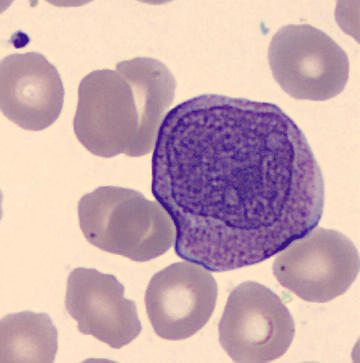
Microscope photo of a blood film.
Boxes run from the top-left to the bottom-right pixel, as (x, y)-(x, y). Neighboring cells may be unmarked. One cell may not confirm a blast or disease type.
Acute promyelocytic leukemia (AML-M3) cell: (151, 90)-(323, 272)